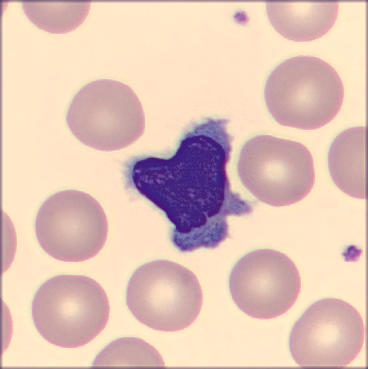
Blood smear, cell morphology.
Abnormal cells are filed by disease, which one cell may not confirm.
Cell type: lymphocyte.